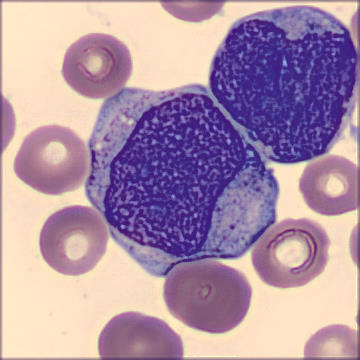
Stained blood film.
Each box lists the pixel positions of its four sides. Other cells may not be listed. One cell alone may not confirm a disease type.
left=83, top=78, right=280, bottom=275: acute promyelocytic leukemia (AML-M3) cell
left=206, top=5, right=358, bottom=165: acute promyelocytic leukemia (AML-M3) cell